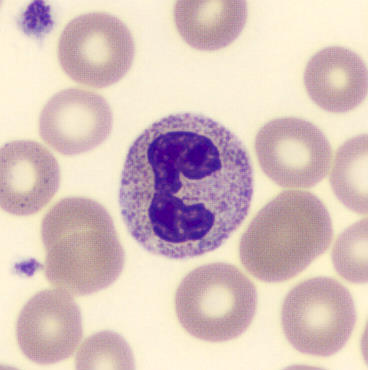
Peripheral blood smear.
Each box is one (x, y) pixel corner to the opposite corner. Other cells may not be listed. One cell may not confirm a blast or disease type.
Neutrophil: (116, 108) to (255, 261)